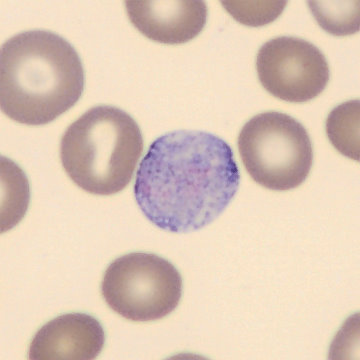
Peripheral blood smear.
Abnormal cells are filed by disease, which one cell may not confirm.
Giant platelet.